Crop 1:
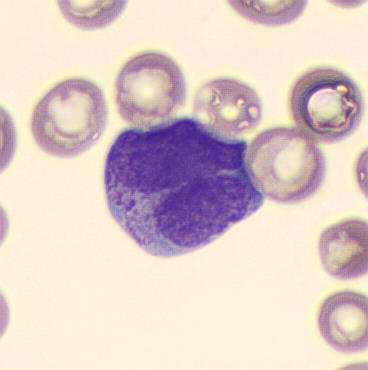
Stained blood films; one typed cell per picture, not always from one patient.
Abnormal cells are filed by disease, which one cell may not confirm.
Acute promyelocytic leukemia (AML-M3) cell.
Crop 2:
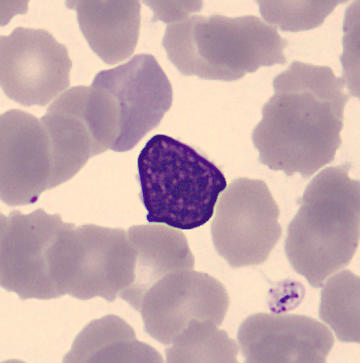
Follicular lymphoma cell.
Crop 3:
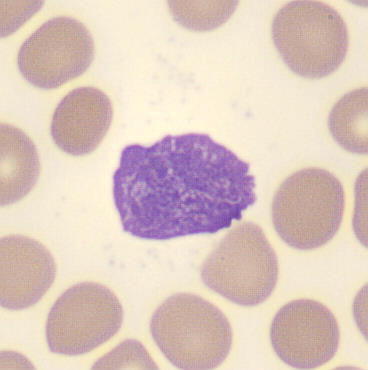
Lysed cell.